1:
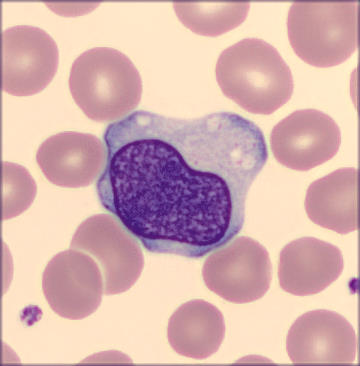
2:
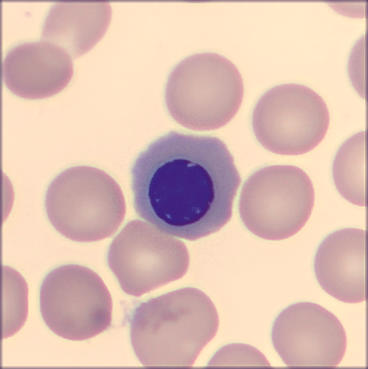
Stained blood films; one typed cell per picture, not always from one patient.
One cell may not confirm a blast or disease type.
1: hyperbasophilic/activated lymphocyte
2: erythroblast